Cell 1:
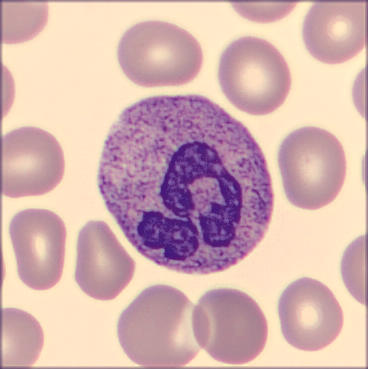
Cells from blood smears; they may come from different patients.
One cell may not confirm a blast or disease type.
Neutrophil.
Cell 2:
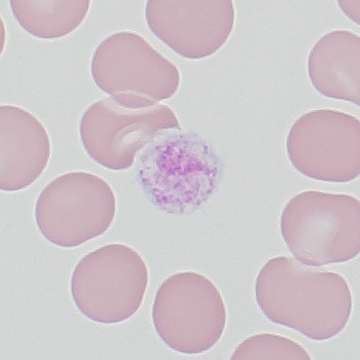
Giant platelet.
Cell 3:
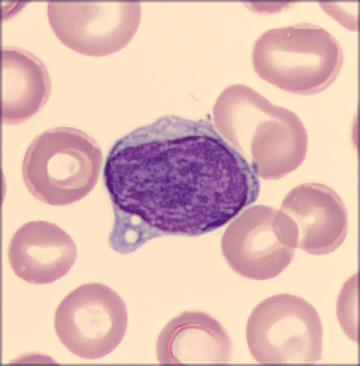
Chronic lymphocytic leukemia cell.